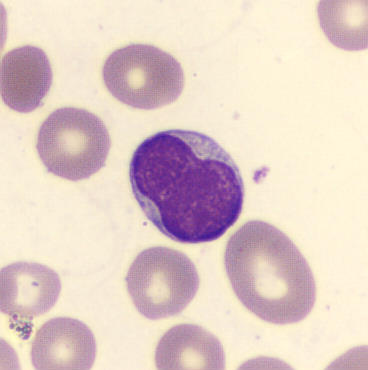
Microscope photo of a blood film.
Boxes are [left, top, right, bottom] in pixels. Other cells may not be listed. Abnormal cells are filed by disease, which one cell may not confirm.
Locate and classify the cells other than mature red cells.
Lymphocyte: [127, 125, 245, 245]